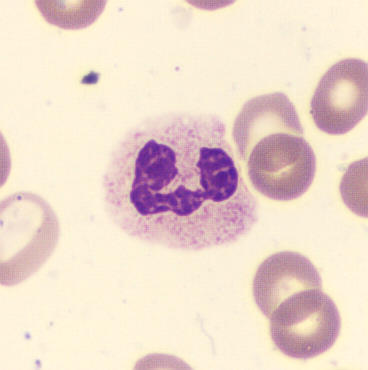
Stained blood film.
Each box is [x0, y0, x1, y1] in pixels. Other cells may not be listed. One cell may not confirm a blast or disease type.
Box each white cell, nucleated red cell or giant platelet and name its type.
Neutrophil: [100, 108, 258, 254]